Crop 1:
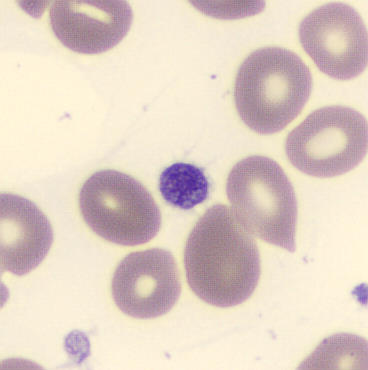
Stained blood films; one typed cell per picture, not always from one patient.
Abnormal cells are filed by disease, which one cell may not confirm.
Giant platelet.
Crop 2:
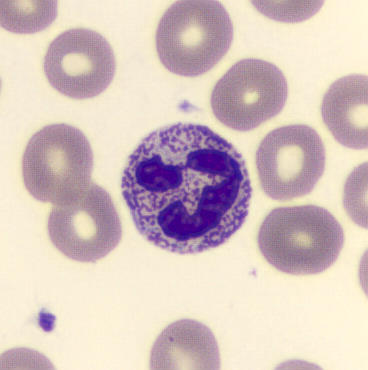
Neutrophil.
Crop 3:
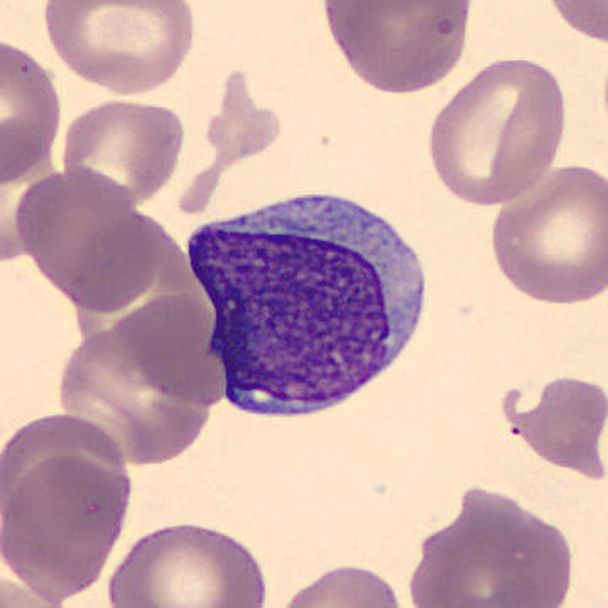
Myeloblast.
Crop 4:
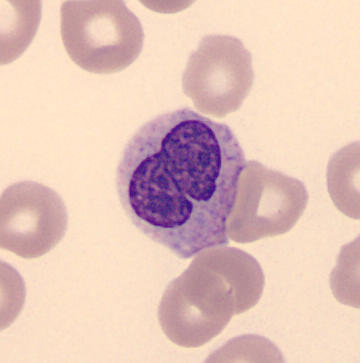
Metamyelocyte.